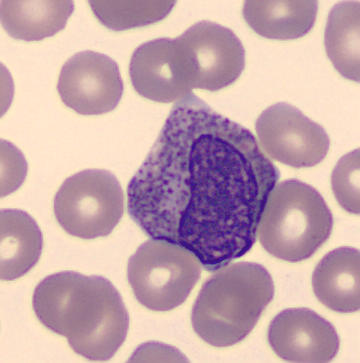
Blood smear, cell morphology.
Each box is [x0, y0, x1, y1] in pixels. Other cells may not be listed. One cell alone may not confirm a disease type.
Myelocyte: [125, 96, 278, 271]